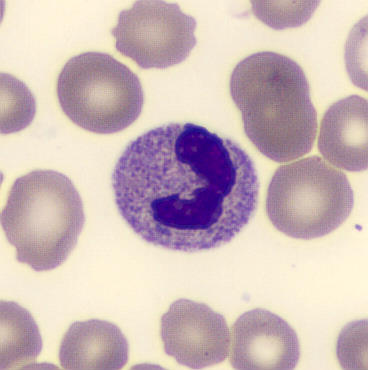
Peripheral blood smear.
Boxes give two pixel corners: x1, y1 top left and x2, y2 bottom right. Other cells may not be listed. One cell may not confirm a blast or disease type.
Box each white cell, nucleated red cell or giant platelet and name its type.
Neutrophil: x1=109 y1=118 x2=261 y2=256